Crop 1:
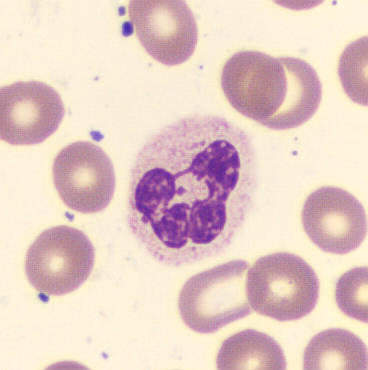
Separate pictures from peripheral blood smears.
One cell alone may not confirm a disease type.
Neutrophil.
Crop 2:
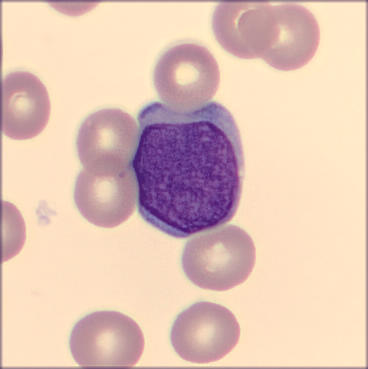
Undifferentiated blast.
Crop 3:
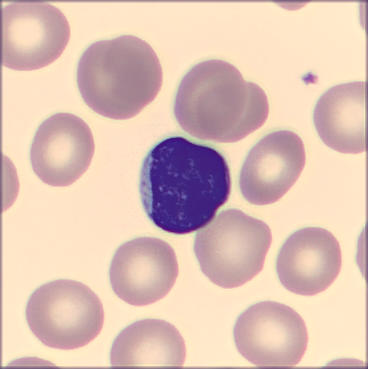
Chronic lymphocytic leukemia cell.
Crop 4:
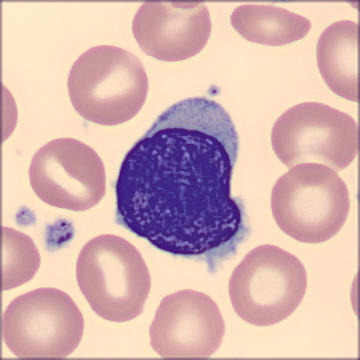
Sézary cell.
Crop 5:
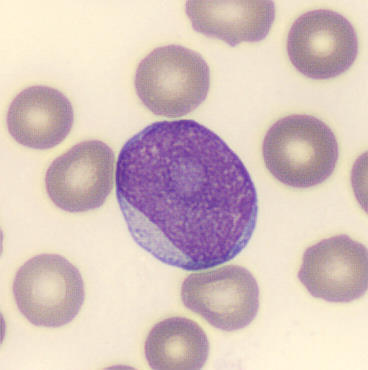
Undifferentiated blast.
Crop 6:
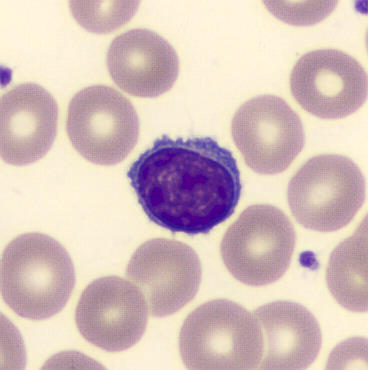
Lymphocyte.
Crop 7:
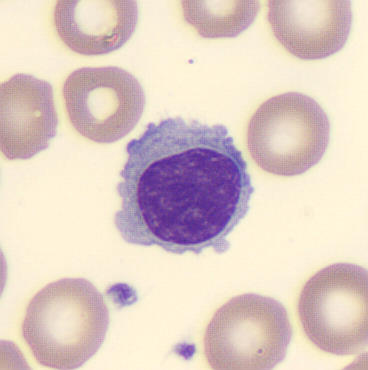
Marginal zone lymphoma cell.
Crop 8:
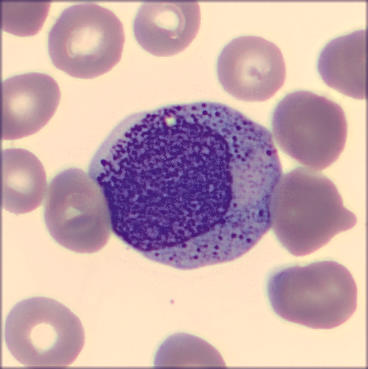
Promyelocyte.